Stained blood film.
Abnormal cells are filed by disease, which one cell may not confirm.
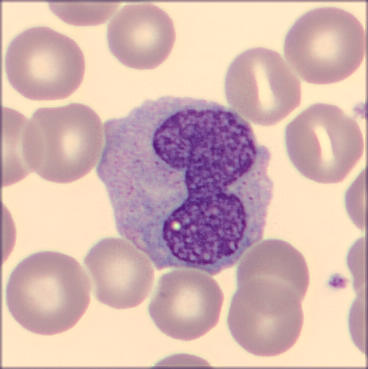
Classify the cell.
Monocyte.